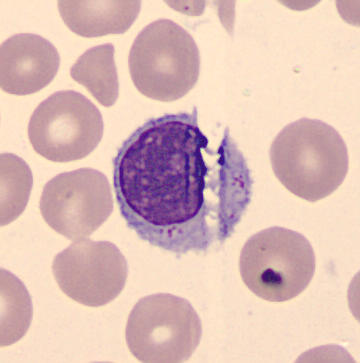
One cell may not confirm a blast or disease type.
Blood smear, cell morphology.
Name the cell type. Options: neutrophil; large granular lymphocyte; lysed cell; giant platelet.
Large granular lymphocyte.